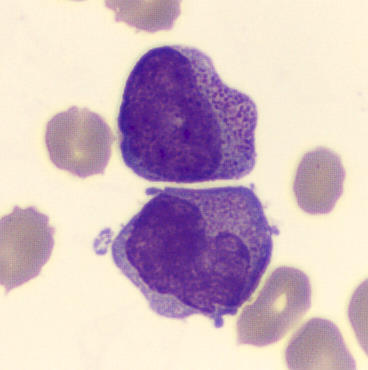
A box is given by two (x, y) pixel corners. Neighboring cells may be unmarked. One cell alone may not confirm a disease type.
Stained blood film.
Acute promyelocytic leukemia (AML-M3) cell: (110, 182)-(277, 325)
Acute promyelocytic leukemia (AML-M3) cell: (113, 44)-(260, 188)